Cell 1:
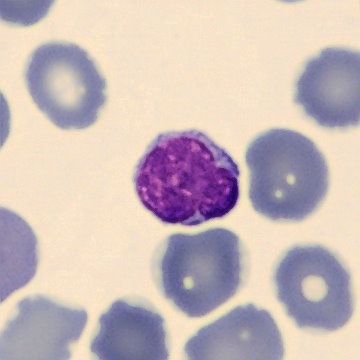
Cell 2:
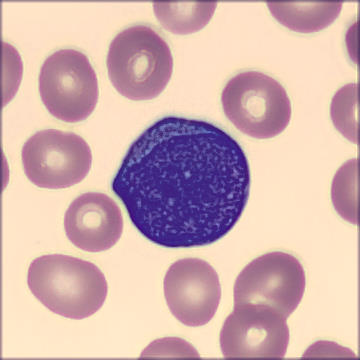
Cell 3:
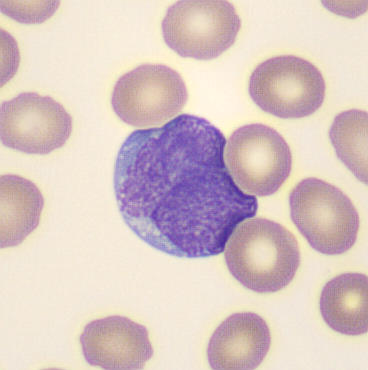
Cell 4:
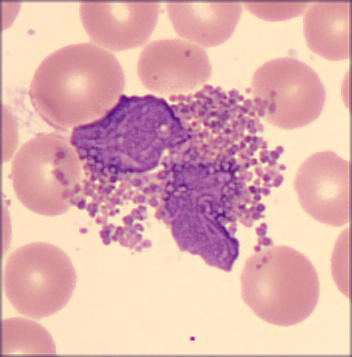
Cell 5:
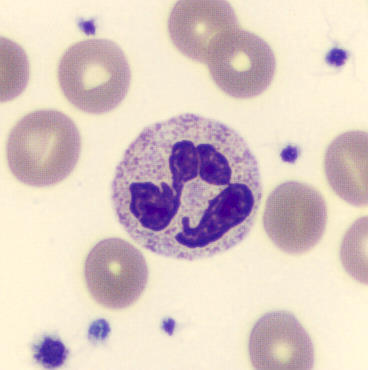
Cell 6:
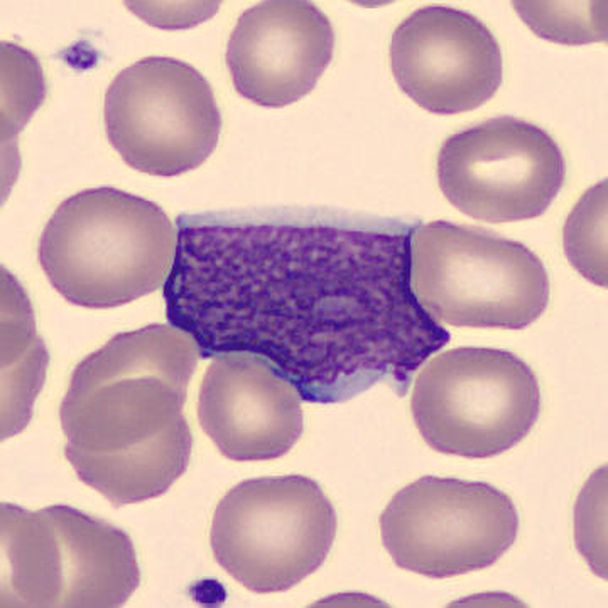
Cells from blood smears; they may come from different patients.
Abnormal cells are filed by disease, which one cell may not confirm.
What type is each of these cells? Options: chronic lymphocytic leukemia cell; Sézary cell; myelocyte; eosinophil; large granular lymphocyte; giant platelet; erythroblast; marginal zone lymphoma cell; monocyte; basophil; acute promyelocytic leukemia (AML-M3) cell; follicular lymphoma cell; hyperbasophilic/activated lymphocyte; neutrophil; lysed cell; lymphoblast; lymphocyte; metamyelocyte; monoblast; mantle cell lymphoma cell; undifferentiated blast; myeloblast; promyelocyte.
Cell 1: chronic lymphocytic leukemia cell
Cell 2: myeloblast
Cell 3: undifferentiated blast
Cell 4: eosinophil
Cell 5: neutrophil
Cell 6: myeloblast